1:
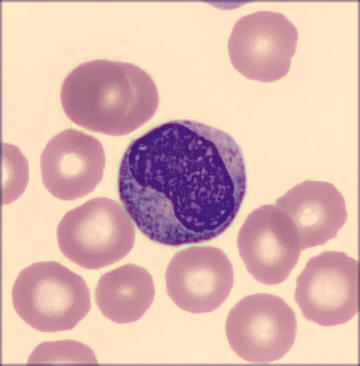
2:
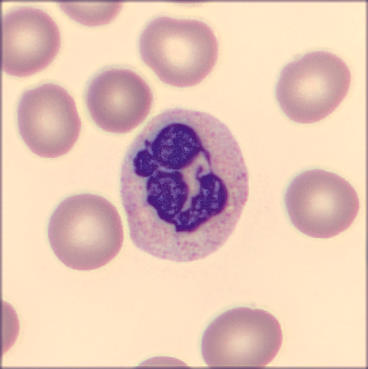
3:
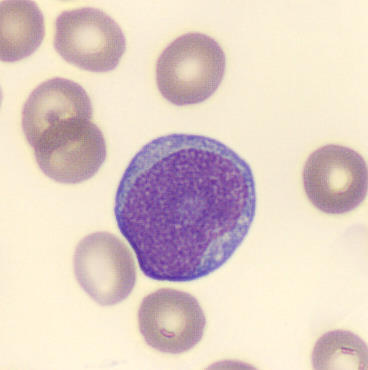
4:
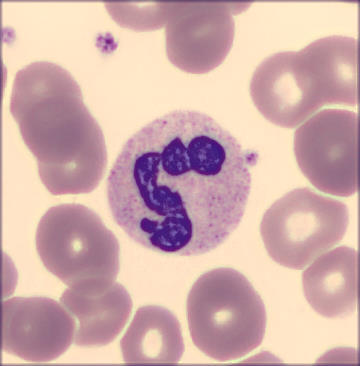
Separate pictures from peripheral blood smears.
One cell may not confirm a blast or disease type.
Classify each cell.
1: metamyelocyte
2: neutrophil
3: undifferentiated blast
4: neutrophil